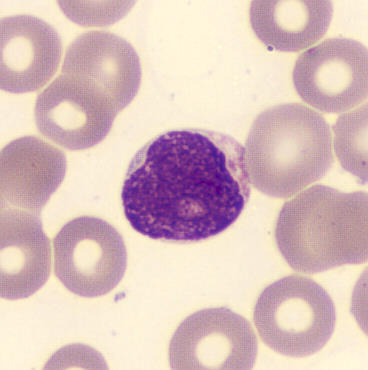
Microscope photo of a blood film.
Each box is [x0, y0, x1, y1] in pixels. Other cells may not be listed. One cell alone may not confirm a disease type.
Myeloblast: [119, 125, 252, 246]